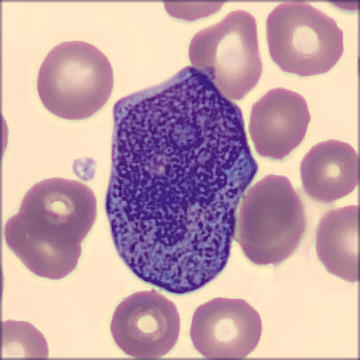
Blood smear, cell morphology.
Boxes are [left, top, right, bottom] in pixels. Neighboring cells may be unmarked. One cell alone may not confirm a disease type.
[104, 61, 259, 298]: acute promyelocytic leukemia (AML-M3) cell